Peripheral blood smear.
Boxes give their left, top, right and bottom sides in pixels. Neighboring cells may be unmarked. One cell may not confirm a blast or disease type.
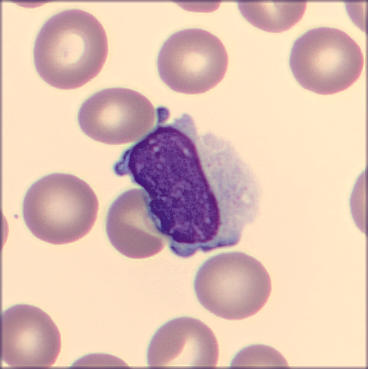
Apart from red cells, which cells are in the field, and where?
Lymphocyte: left=113, top=113, right=257, bottom=261